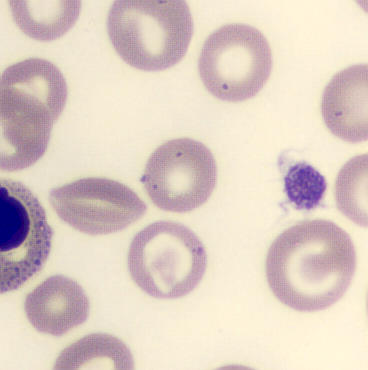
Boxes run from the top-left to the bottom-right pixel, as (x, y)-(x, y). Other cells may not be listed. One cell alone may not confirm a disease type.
Blood smear, cell morphology.
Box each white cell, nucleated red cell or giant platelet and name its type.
Giant platelet: (269, 125)-(323, 245)